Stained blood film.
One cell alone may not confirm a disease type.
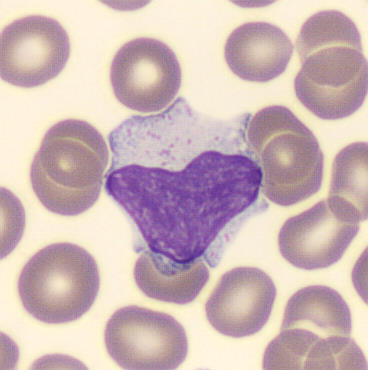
The cell is a large granular lymphocyte.